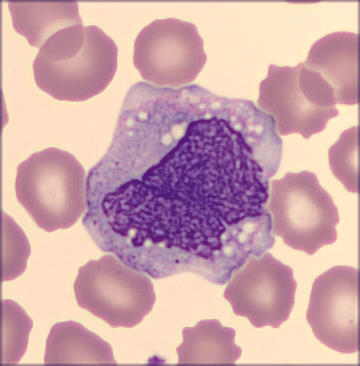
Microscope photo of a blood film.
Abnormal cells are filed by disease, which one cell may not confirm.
This is a monocyte.